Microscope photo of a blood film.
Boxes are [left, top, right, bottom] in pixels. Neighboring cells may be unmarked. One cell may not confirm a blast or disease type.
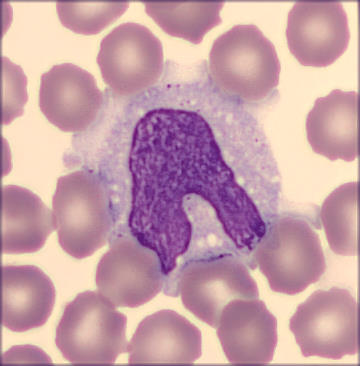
Monocyte: [91, 62, 279, 295]